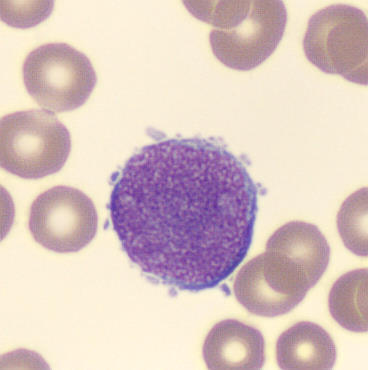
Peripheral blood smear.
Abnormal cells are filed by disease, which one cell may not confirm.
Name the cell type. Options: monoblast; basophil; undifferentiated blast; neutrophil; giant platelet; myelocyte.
Undifferentiated blast.